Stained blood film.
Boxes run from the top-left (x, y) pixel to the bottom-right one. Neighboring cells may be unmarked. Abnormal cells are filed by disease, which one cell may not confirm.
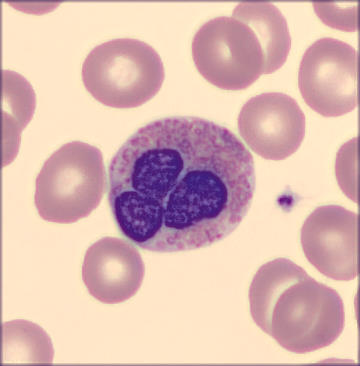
Eosinophil: (106, 114) to (256, 256)